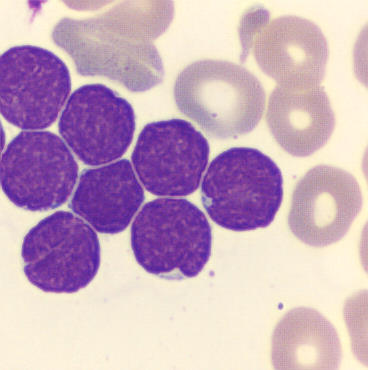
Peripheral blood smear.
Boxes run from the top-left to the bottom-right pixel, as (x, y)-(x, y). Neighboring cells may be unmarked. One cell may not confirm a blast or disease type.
5 cells are marked: follicular lymphoma cell (5).
Follicular lymphoma cell: (58, 82)-(135, 165)
Follicular lymphoma cell: (70, 158)-(142, 232)
Follicular lymphoma cell: (128, 196)-(215, 282)
Follicular lymphoma cell: (132, 118)-(209, 196)
Follicular lymphoma cell: (194, 112)-(281, 228)